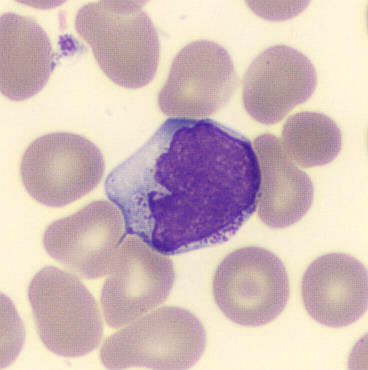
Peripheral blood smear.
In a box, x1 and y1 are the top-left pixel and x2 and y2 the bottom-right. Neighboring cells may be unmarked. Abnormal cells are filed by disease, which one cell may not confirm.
Hyperbasophilic/activated lymphocyte: x1=105 y1=116 x2=264 y2=257